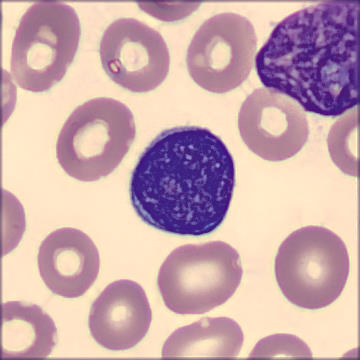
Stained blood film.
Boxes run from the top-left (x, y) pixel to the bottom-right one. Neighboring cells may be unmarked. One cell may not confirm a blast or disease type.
(127, 123) to (238, 237): lymphocyte